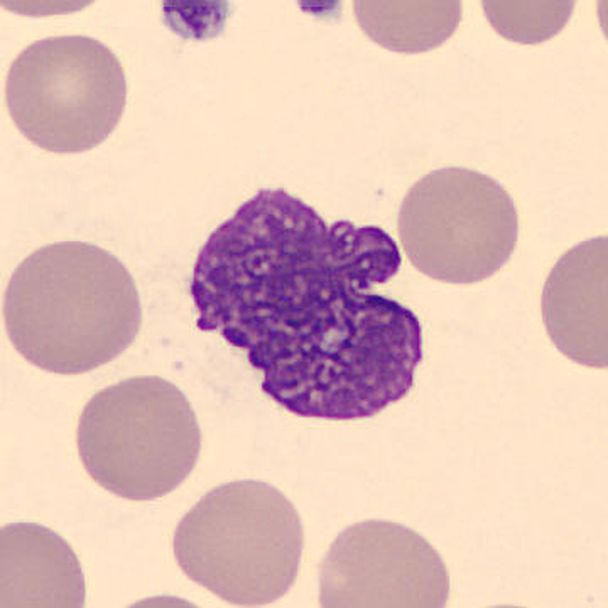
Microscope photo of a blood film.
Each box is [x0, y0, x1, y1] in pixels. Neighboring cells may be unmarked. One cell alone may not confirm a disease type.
[186, 187, 425, 426]: lysed cell